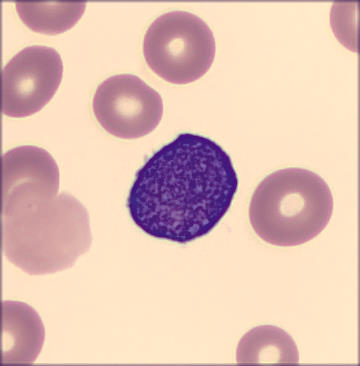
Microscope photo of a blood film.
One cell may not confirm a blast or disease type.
Cell type: lymphoblast.